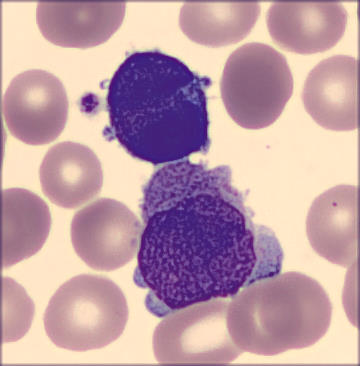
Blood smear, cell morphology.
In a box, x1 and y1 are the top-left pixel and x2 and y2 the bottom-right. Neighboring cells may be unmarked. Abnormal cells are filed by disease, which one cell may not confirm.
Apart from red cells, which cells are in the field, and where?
Acute promyelocytic leukemia (AML-M3) cell: x1=106 y1=49 x2=210 y2=165
Acute promyelocytic leukemia (AML-M3) cell: x1=131 y1=158 x2=267 y2=320